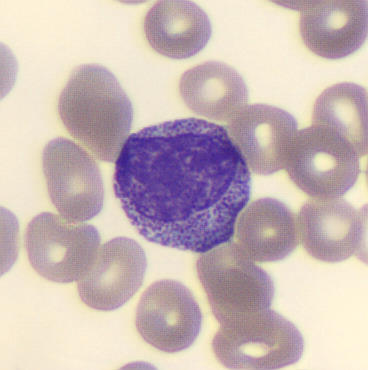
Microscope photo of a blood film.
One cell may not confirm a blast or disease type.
Classified as a myelocyte.